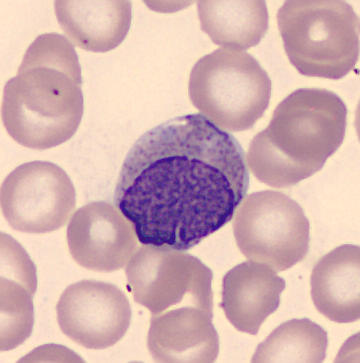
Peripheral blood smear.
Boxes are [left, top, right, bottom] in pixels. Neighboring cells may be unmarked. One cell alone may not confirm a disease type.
Myelocyte: [113, 113, 250, 254]